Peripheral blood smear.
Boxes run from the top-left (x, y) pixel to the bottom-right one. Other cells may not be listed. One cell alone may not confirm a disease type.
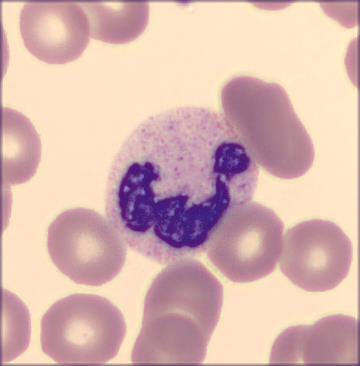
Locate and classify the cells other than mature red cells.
Neutrophil: (104, 105) to (256, 265)